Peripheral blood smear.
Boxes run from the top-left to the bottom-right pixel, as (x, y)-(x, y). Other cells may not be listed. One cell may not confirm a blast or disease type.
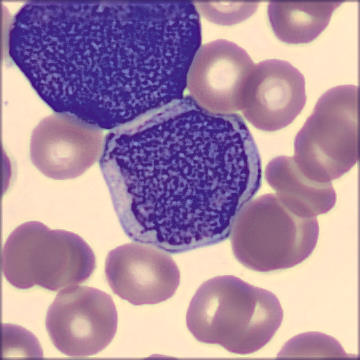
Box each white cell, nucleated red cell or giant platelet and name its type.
Acute promyelocytic leukemia (AML-M3) cell: (5, 0)-(211, 94)
Acute promyelocytic leukemia (AML-M3) cell: (98, 96)-(259, 253)